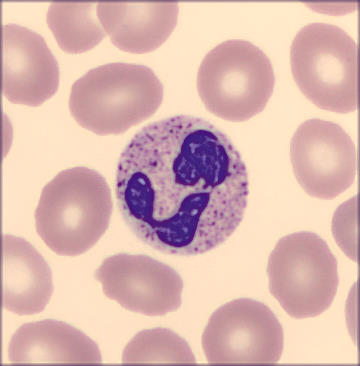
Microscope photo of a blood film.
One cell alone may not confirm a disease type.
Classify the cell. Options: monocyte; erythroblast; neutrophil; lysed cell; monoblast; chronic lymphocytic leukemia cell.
Neutrophil.